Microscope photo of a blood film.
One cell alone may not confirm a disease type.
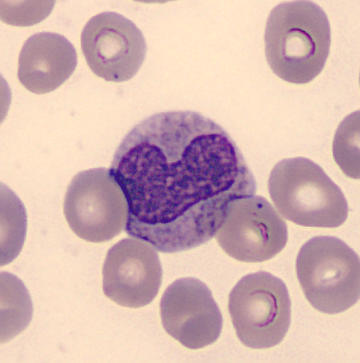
Metamyelocyte.